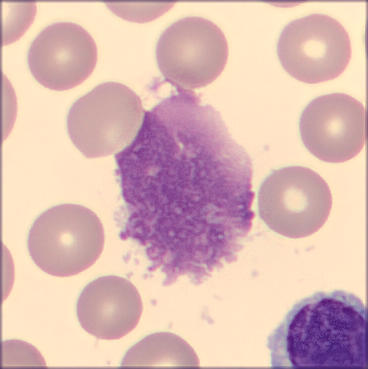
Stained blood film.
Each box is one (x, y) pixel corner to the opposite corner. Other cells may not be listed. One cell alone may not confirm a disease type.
Lysed cell: (113, 90) to (255, 287)